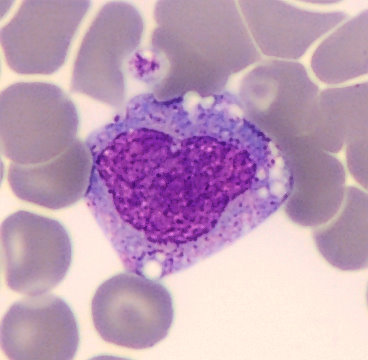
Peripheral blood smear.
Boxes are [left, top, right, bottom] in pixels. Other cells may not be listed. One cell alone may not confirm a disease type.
[80, 74, 284, 281]: monocyte